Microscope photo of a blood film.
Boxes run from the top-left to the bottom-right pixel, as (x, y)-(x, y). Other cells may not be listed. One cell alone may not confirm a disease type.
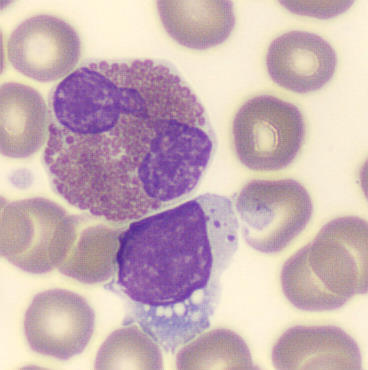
(35, 48)-(185, 212): eosinophil
(111, 192)-(239, 352): large granular lymphocyte